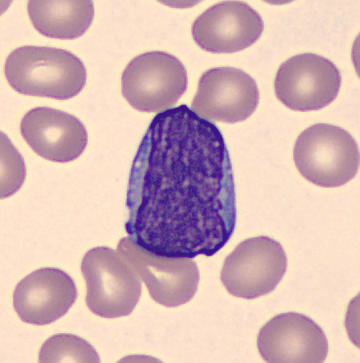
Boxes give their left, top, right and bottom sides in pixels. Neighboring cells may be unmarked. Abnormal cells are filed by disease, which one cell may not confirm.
Microscope photo of a blood film.
Lymphoblast: left=120, top=105, right=240, bottom=262